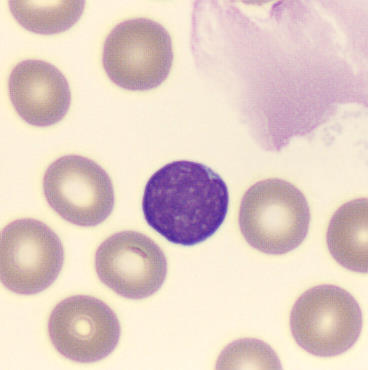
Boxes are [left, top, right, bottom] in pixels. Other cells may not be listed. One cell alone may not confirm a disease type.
Blood smear, cell morphology.
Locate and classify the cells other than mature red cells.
Follicular lymphoma cell: [139, 156, 231, 246]